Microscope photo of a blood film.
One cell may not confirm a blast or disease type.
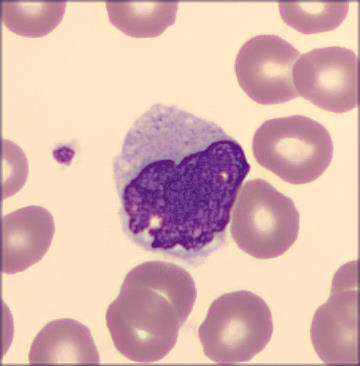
Classified as a monocyte.